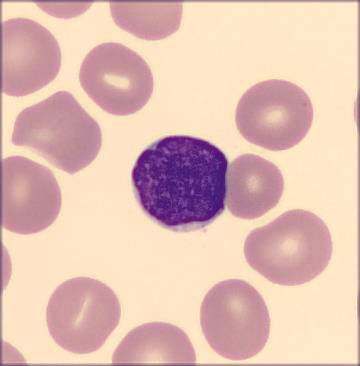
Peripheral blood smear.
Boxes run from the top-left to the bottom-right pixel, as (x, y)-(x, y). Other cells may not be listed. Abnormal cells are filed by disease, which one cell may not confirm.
(130, 133)-(229, 233): follicular lymphoma cell